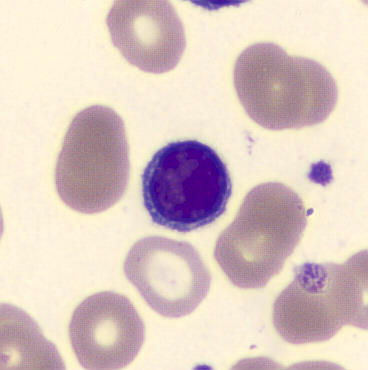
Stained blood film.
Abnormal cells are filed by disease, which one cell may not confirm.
Classified as a lymphocyte.